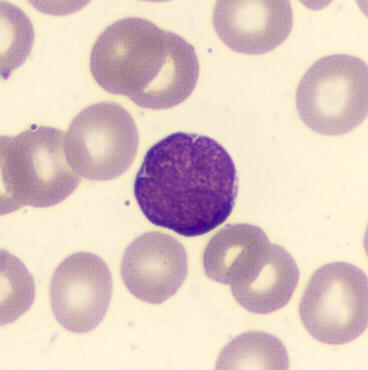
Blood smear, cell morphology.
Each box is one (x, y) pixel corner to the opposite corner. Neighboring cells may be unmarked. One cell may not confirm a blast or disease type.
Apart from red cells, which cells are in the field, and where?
Mantle cell lymphoma cell: (132, 127) to (240, 237)